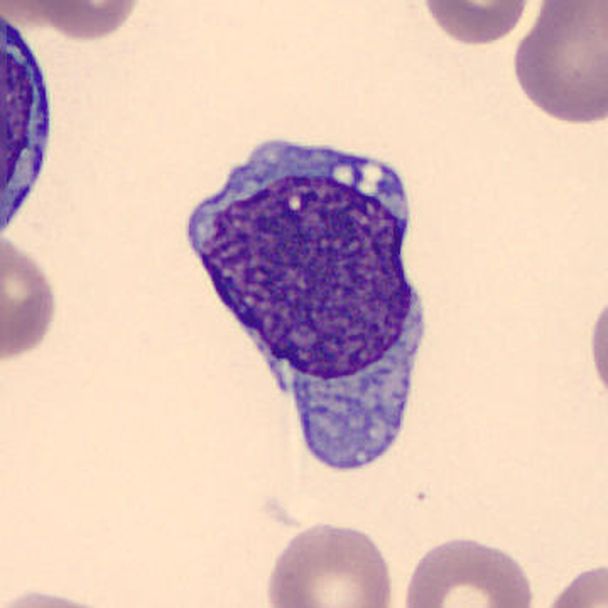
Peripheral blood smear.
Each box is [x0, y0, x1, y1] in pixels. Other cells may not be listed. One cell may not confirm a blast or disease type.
Monoblast: [187, 136, 427, 475]